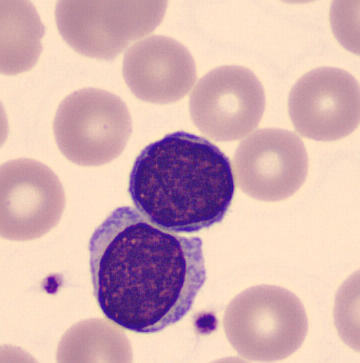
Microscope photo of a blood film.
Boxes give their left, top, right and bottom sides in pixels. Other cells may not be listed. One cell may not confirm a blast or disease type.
left=88, top=206, right=204, bottom=334: chronic lymphocytic leukemia cell
left=127, top=129, right=235, bottom=232: chronic lymphocytic leukemia cell